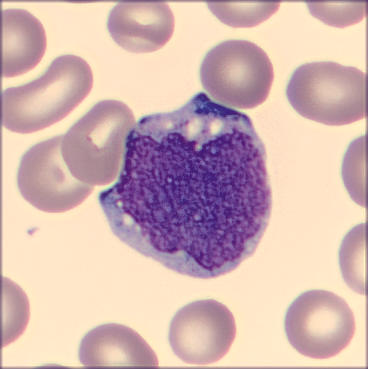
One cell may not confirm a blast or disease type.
Microscope photo of a blood film.
Acute promyelocytic leukemia (AML-M3) cell.